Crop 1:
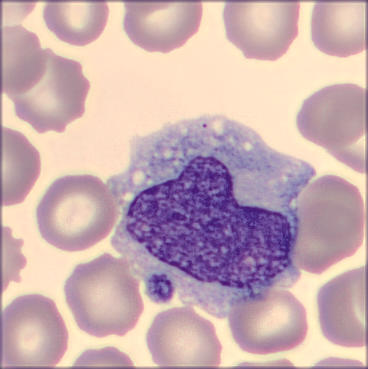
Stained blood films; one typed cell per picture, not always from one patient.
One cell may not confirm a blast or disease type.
Monocyte.
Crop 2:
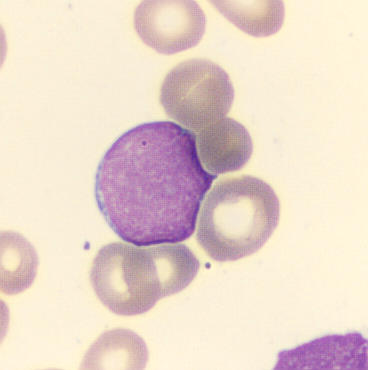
Lymphoblast.